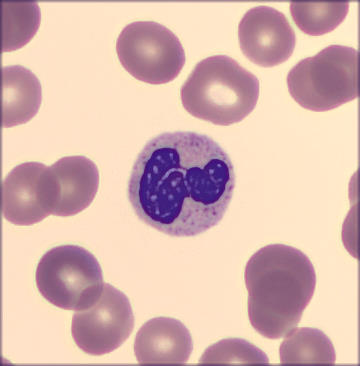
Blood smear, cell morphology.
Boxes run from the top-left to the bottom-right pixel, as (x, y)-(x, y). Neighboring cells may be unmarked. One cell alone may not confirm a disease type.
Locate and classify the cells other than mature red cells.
Neutrophil: (127, 129)-(236, 239)